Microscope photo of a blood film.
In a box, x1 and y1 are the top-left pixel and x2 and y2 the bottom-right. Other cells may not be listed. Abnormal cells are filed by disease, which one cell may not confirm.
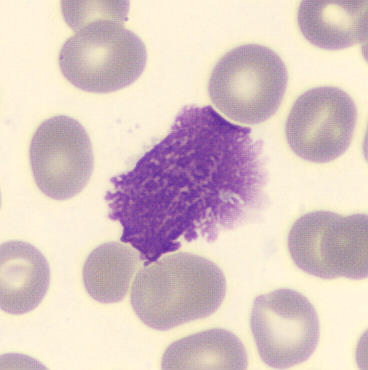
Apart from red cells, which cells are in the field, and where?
Lysed cell: x1=105 y1=101 x2=270 y2=264